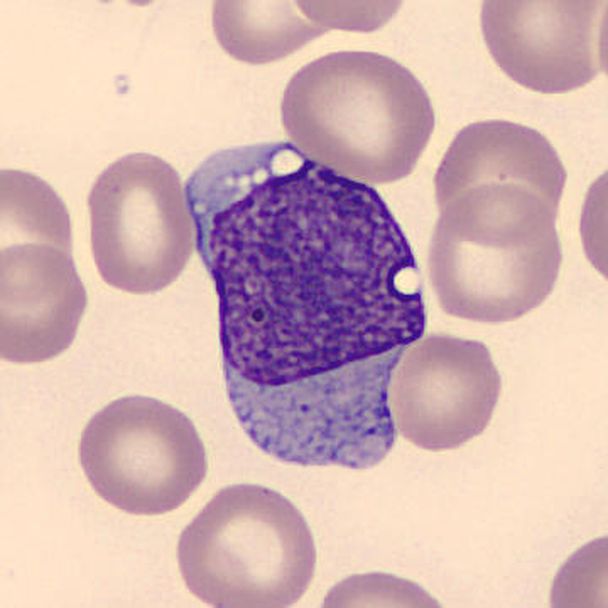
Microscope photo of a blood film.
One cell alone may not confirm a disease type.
This is a myeloblast.